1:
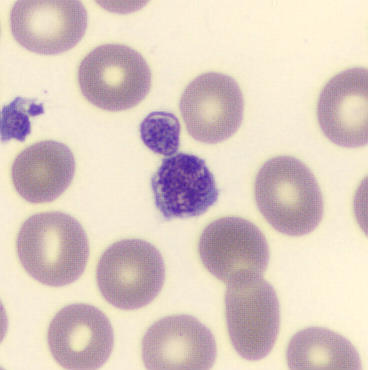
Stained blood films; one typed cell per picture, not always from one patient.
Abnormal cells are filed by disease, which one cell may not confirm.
Giant platelet.
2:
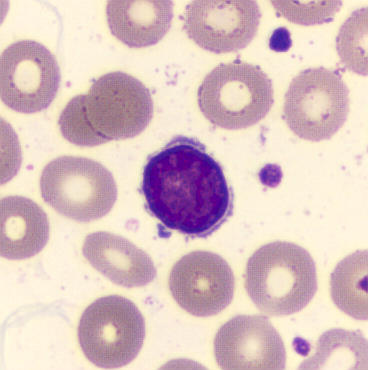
Lymphocyte.
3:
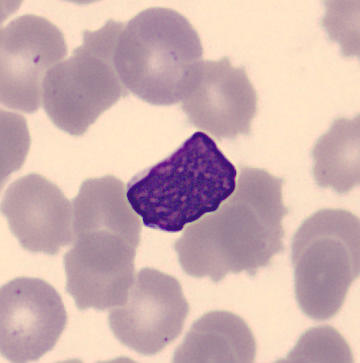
Follicular lymphoma cell.
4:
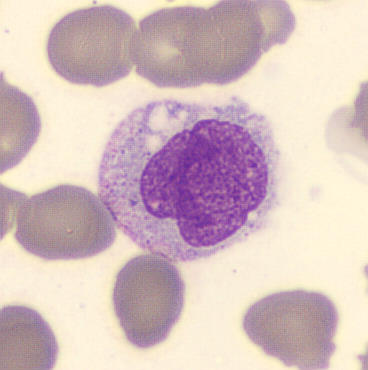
Monoblast.
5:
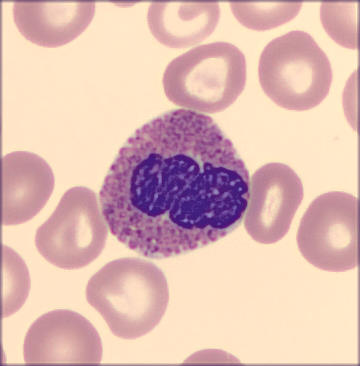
Eosinophil.
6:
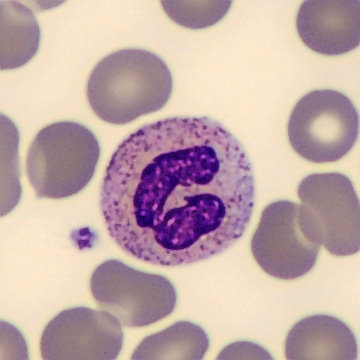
Neutrophil.